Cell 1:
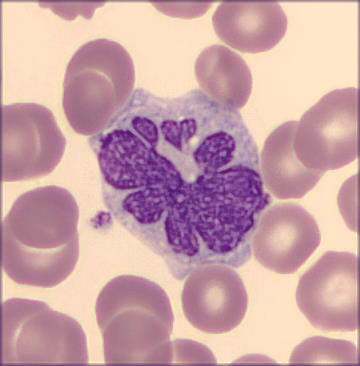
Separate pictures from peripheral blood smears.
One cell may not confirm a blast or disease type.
Monocyte.
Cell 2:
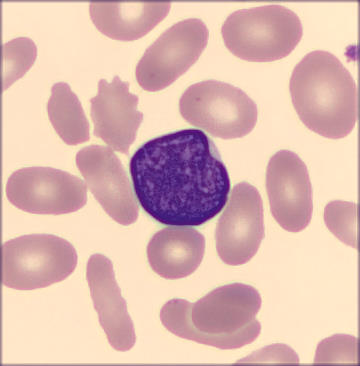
Lymphoblast.
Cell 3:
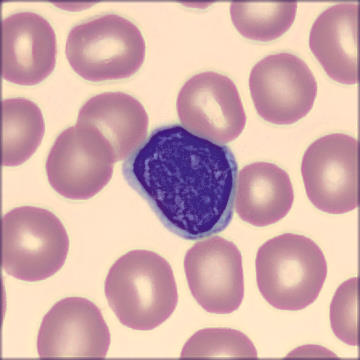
Chronic lymphocytic leukemia cell.
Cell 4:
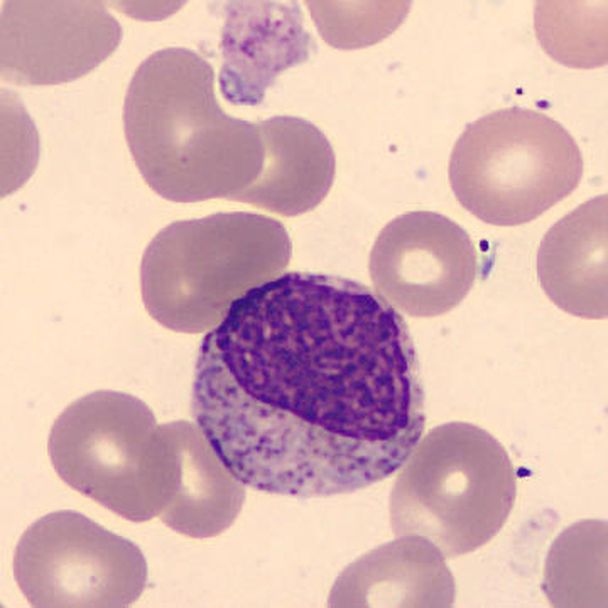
Myelocyte.
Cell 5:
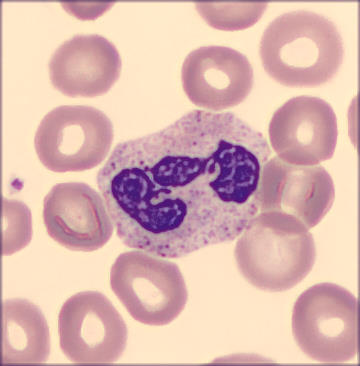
Neutrophil.
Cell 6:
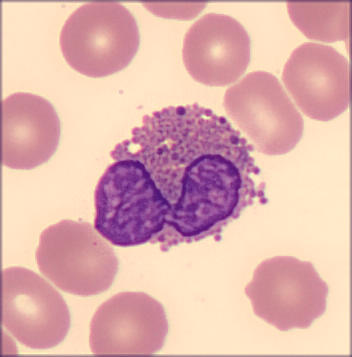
Eosinophil.